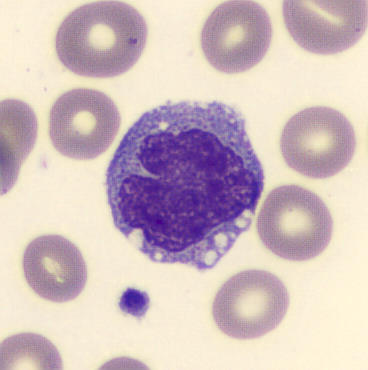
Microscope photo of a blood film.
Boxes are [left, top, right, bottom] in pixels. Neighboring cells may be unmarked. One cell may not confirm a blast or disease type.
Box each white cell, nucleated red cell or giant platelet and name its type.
Monocyte: [104, 97, 267, 271]